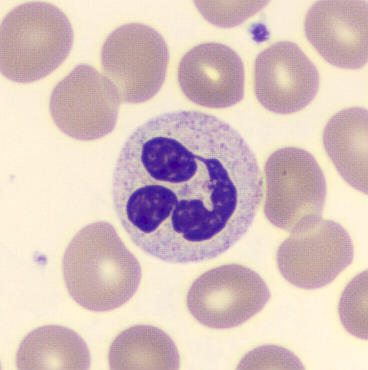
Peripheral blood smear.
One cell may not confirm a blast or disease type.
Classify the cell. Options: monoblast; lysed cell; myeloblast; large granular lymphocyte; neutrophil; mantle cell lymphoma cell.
The cell is a neutrophil.